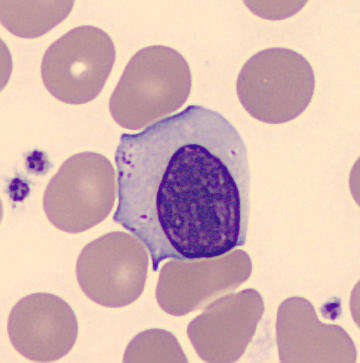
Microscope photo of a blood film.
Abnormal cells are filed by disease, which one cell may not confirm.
This is a large granular lymphocyte.